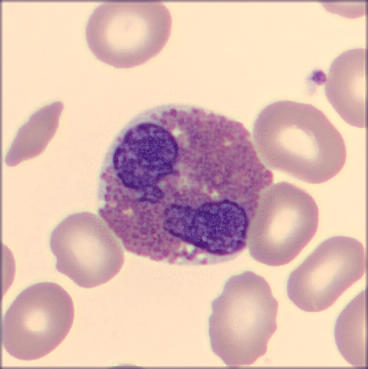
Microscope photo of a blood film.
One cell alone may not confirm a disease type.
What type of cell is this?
This is an eosinophil.